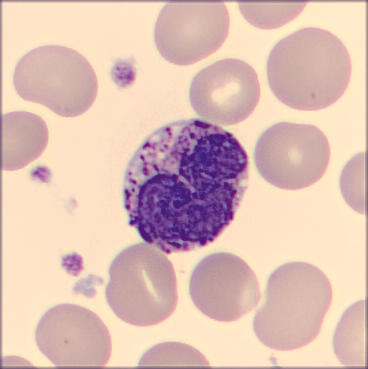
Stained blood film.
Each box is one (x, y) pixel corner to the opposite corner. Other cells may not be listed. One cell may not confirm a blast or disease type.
Basophil: (120, 117) to (250, 255)